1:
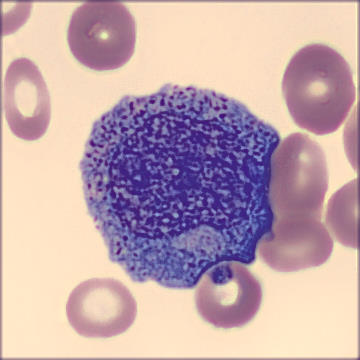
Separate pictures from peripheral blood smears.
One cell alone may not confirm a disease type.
Promyelocyte.
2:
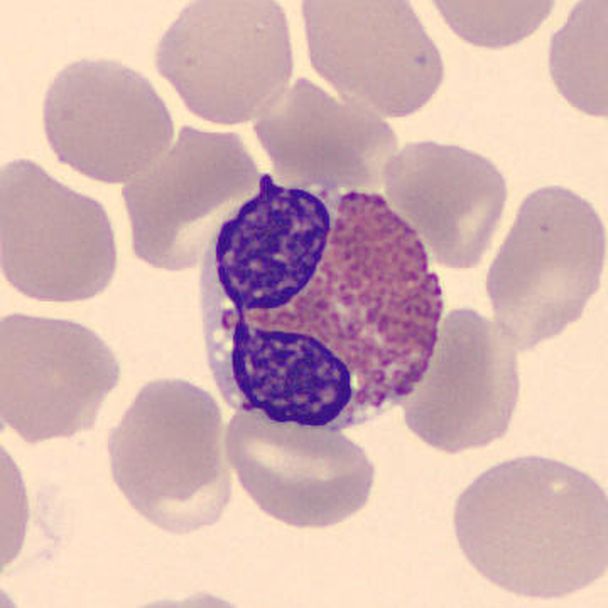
Eosinophil.
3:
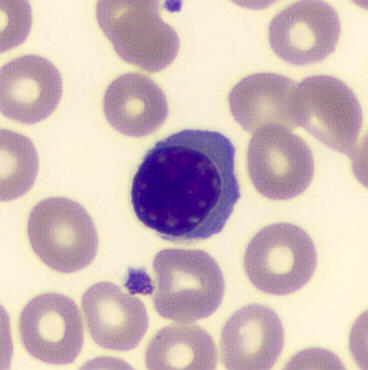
Erythroblast.
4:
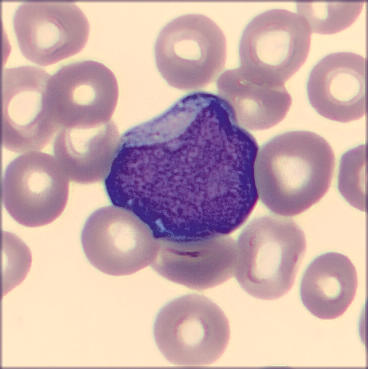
Myeloblast.